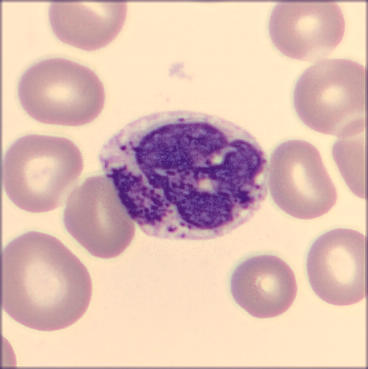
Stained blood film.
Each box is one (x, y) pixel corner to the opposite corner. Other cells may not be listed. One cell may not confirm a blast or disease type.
Basophil: (99, 106) to (268, 241)